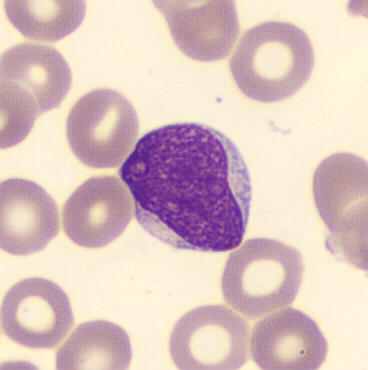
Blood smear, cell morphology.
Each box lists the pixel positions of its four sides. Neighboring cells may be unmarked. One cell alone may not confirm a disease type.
Undifferentiated blast or myeloblast (labeled differently on repeated readings): left=121, top=119, right=256, bottom=257